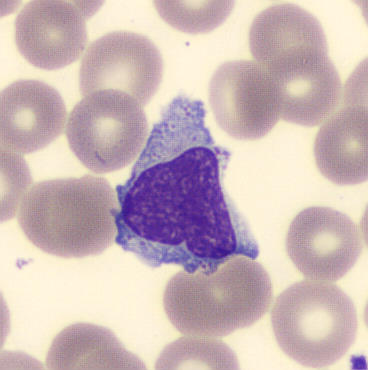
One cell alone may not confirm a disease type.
Microscope photo of a blood film.
The cell is a hyperbasophilic/activated lymphocyte.